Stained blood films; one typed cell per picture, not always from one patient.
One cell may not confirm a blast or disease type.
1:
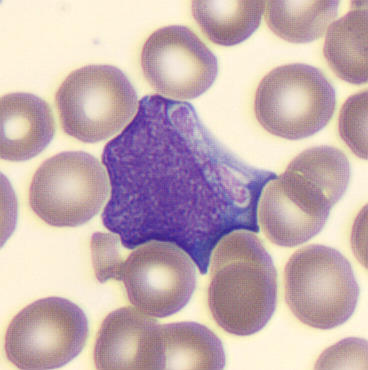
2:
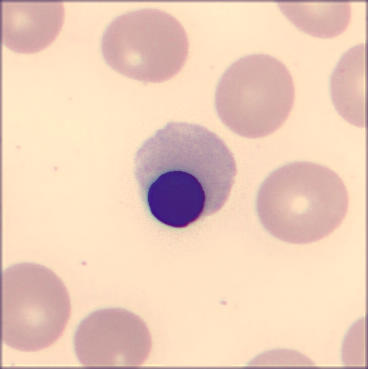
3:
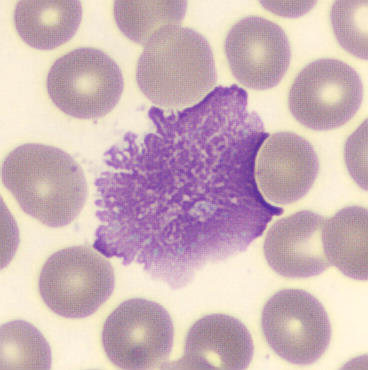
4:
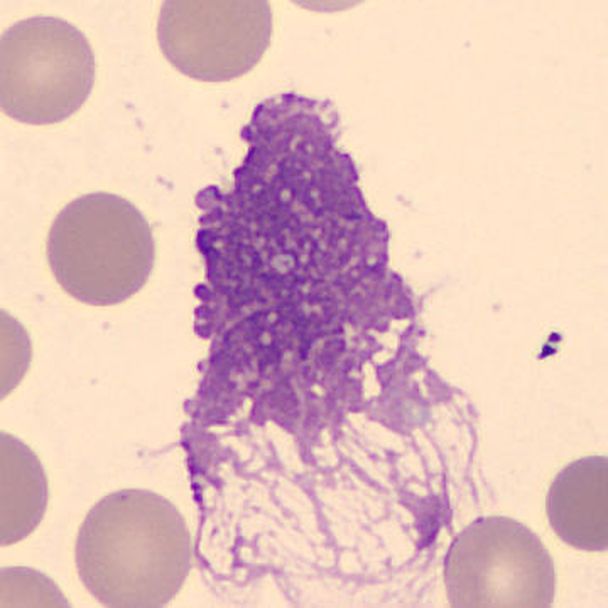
1: myeloblast
2: erythroblast
3: lysed cell
4: lysed cell